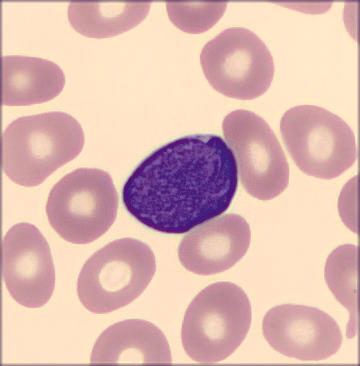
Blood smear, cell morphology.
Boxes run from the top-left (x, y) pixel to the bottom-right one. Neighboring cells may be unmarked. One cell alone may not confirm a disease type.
(120, 133) to (239, 235): lymphoblast